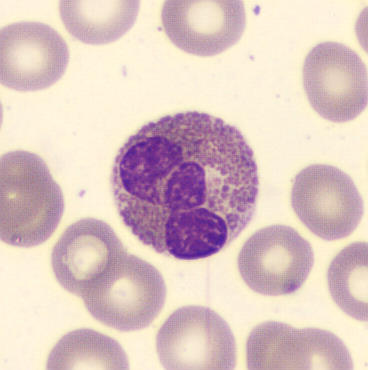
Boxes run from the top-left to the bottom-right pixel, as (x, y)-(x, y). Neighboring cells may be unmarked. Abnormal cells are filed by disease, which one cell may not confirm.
Blood smear, cell morphology.
Eosinophil: (108, 105)-(262, 260)